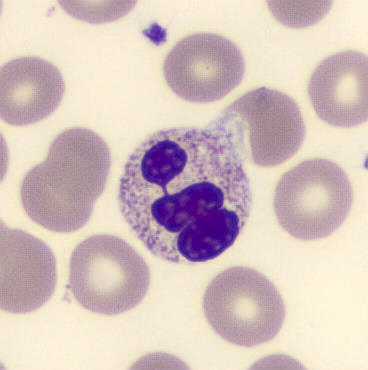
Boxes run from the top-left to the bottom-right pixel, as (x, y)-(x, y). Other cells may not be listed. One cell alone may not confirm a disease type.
Stained blood film.
Neutrophil: (115, 123)-(252, 266)